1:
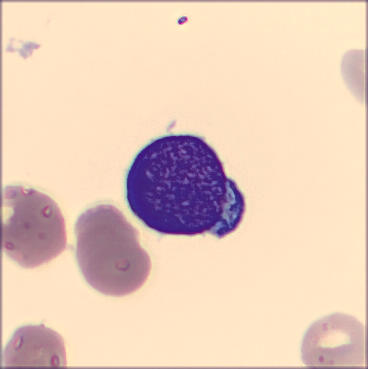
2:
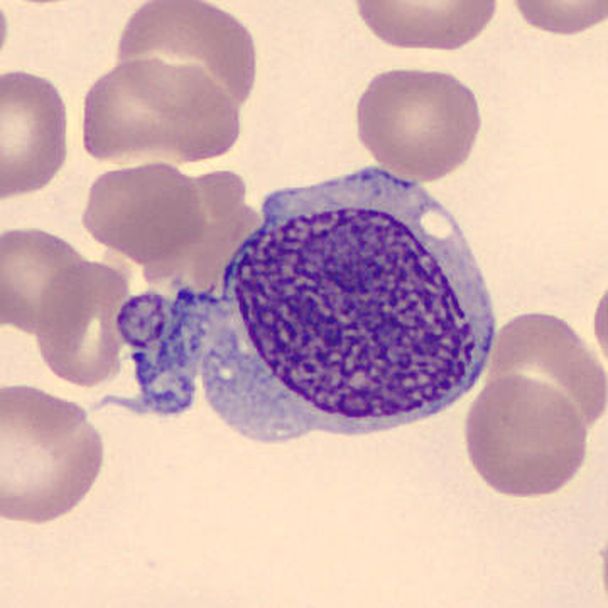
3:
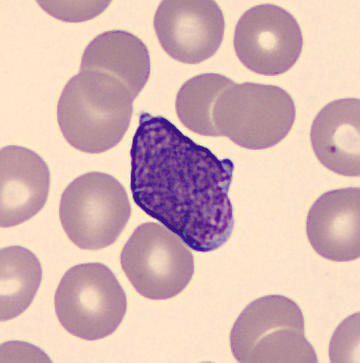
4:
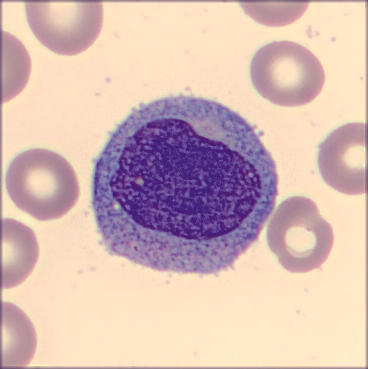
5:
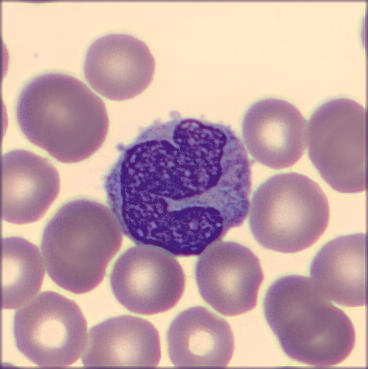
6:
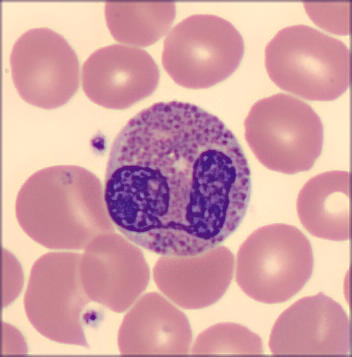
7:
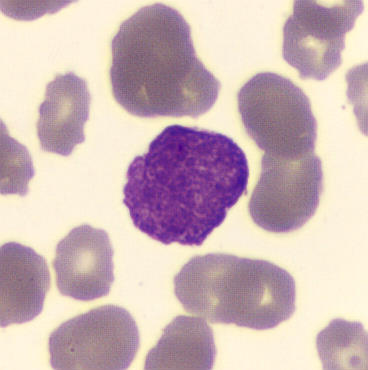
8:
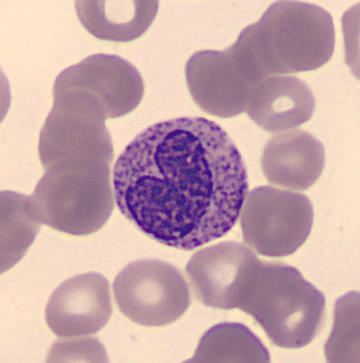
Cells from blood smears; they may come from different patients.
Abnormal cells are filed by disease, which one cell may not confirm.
1: lymphoblast
2: myeloblast
3: lymphoblast
4: monoblast
5: monocyte
6: eosinophil
7: acute promyelocytic leukemia (AML-M3) cell
8: metamyelocyte